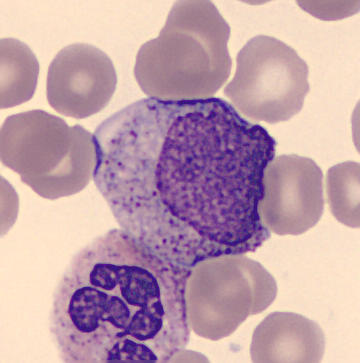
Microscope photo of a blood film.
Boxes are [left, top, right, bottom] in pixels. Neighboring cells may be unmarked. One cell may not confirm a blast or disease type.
Myelocyte: [92, 94, 274, 268]